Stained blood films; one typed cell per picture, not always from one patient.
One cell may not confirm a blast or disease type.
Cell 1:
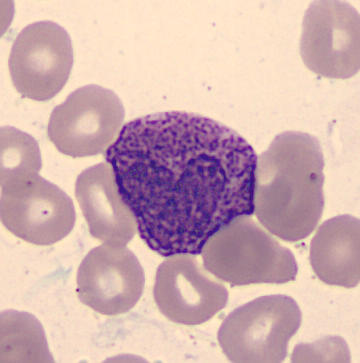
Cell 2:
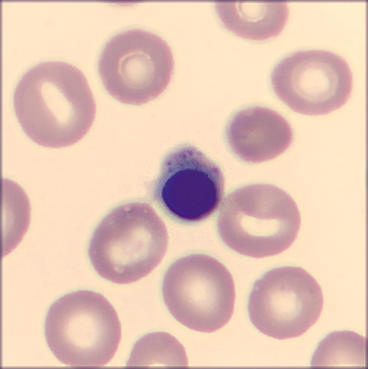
Cell 1: metamyelocyte
Cell 2: erythroblast